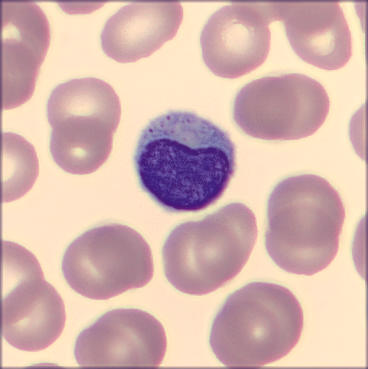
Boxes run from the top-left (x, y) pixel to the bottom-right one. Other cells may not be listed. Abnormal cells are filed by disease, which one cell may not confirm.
Peripheral blood smear.
Lymphocyte: (132, 107) to (236, 214)